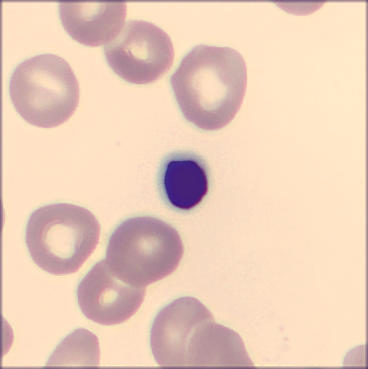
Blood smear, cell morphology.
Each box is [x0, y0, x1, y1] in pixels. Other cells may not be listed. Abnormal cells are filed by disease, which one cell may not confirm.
Erythroblast: [154, 148, 210, 210]